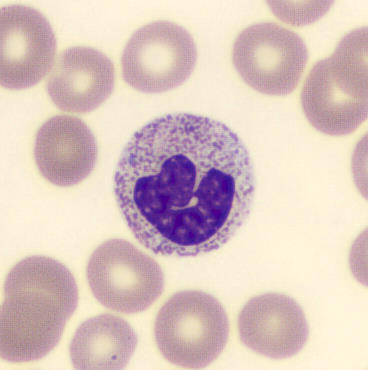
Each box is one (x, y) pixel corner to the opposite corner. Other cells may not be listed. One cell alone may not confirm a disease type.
Microscope photo of a blood film.
Neutrophil: (112, 107) to (257, 259)